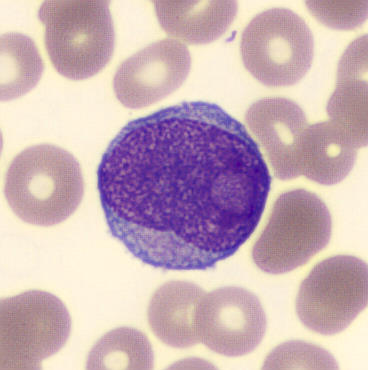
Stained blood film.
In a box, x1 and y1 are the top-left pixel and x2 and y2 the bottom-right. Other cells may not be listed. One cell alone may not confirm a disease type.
x1=95 y1=99 x2=271 y2=275: monoblast